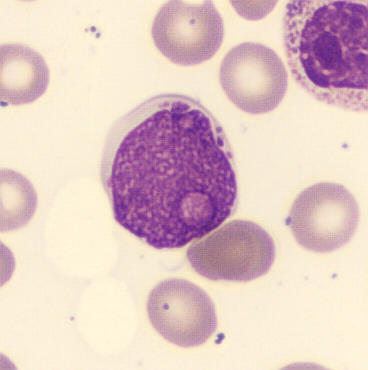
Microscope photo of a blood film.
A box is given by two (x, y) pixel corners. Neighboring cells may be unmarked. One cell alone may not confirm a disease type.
(99, 90)-(241, 250): lymphoblast